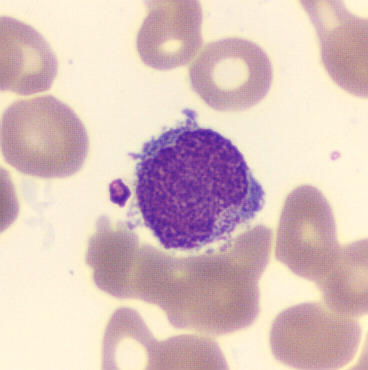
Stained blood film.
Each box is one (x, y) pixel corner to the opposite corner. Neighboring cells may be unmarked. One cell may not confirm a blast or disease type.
Acute promyelocytic leukemia (AML-M3) cell: (131, 117) to (266, 251)